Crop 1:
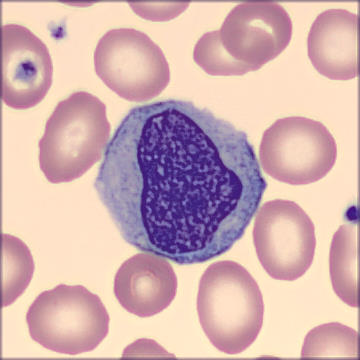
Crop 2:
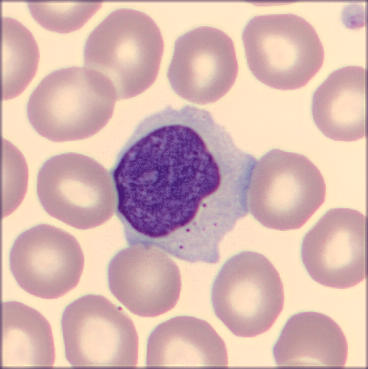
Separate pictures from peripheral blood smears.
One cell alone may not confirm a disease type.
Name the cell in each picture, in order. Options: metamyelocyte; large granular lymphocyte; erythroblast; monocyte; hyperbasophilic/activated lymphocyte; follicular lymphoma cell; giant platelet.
Crop 1: monocyte
Crop 2: large granular lymphocyte